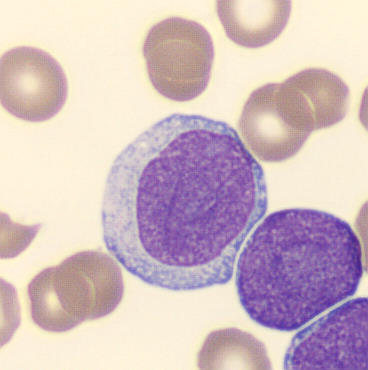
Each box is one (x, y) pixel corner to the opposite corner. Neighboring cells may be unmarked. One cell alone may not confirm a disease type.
Stained blood film.
(96, 106) to (269, 295): monoblast
(235, 217) to (358, 318): monoblast